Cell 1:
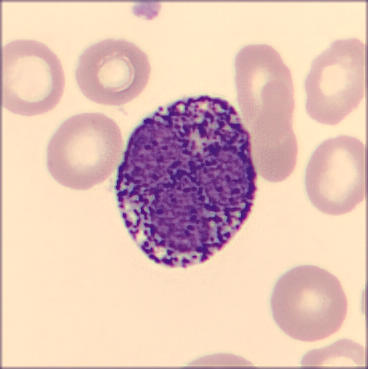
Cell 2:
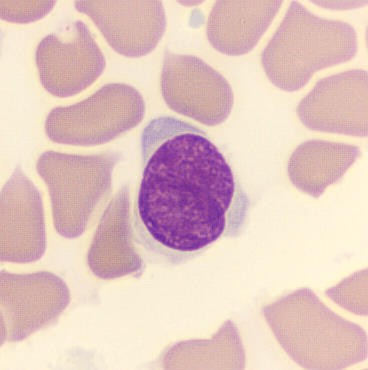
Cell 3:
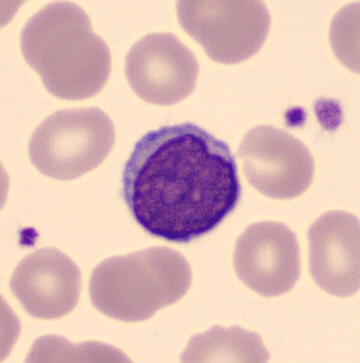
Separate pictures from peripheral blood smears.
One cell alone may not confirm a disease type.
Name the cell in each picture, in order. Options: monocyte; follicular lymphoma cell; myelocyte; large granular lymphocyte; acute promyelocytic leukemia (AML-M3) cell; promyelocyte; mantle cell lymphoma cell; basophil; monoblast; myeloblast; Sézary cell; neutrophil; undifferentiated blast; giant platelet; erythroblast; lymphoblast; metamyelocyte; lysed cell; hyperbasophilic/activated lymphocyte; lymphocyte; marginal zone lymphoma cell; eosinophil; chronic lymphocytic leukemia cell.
Cell 1: basophil
Cell 2: Sézary cell
Cell 3: marginal zone lymphoma cell